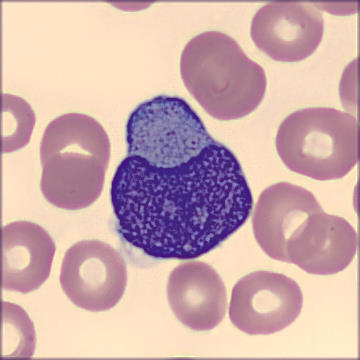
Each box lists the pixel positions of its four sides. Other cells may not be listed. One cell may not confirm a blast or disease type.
Microscope photo of a blood film.
left=109, top=96, right=253, bottom=265: myeloblast